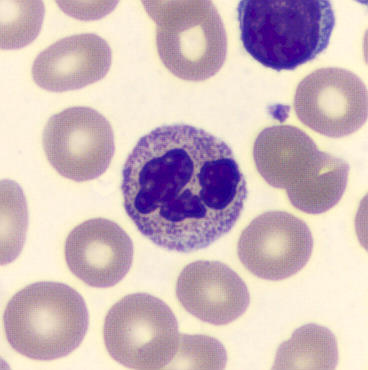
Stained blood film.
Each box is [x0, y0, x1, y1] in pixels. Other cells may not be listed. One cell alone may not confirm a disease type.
Neutrophil: [118, 121, 250, 256]